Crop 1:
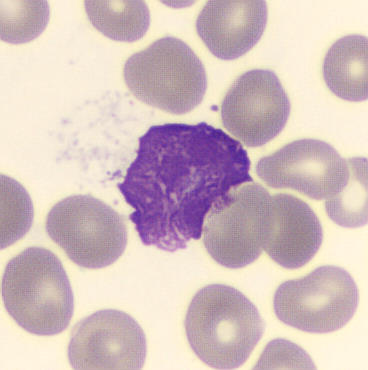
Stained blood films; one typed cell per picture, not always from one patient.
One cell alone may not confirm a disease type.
Lysed cell.
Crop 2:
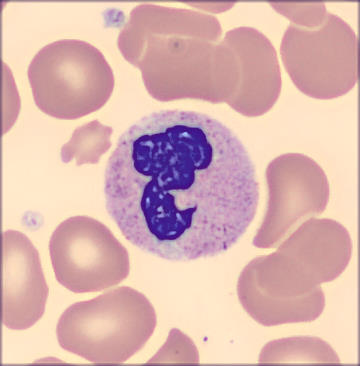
Neutrophil.